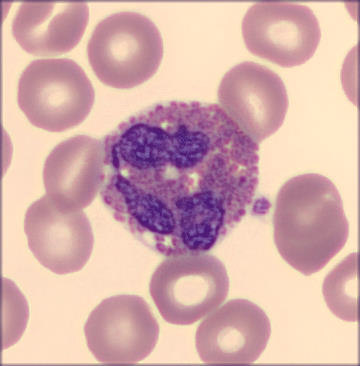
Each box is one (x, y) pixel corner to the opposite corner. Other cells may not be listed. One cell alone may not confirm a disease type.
Blood smear, cell morphology.
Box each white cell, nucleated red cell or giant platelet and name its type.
Eosinophil: (98, 98) to (259, 257)